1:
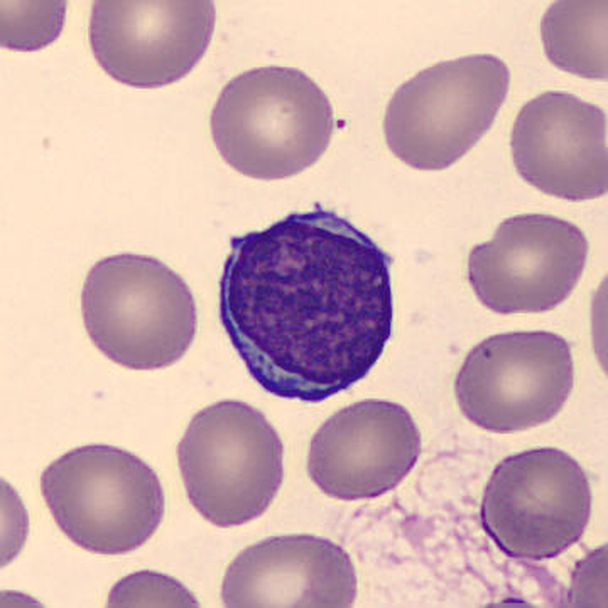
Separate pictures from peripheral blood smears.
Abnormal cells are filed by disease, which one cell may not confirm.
Marginal zone lymphoma cell.
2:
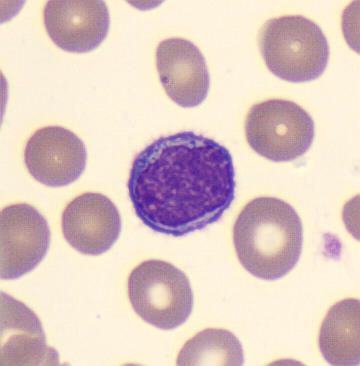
Lymphocyte.